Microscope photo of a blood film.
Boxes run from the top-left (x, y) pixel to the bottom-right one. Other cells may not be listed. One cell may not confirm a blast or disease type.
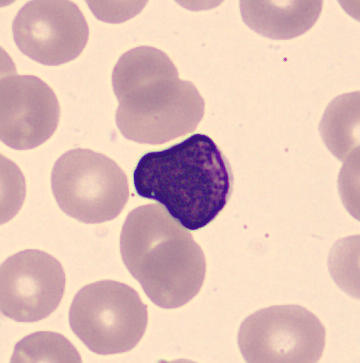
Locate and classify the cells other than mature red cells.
Follicular lymphoma cell: (132, 131) to (233, 229)